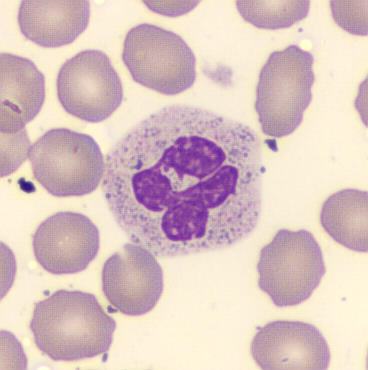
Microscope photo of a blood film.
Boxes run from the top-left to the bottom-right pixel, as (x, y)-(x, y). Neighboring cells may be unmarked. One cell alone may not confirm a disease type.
Neutrophil: (102, 102)-(265, 259)